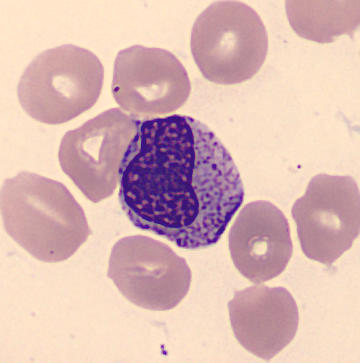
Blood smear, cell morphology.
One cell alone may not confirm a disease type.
The cell is a metamyelocyte.